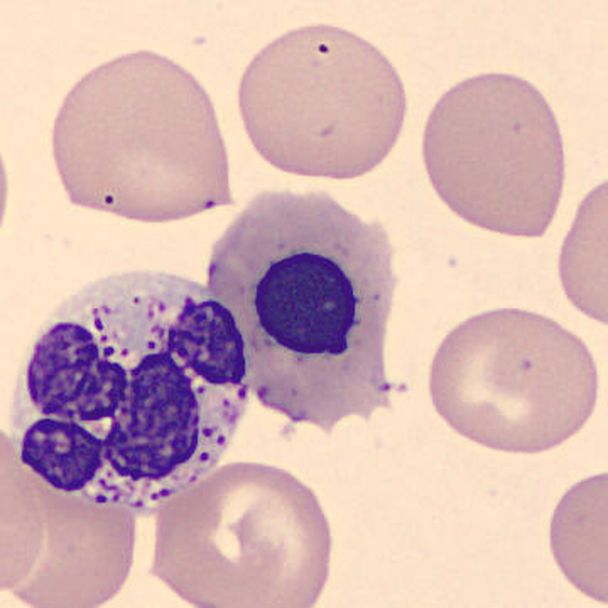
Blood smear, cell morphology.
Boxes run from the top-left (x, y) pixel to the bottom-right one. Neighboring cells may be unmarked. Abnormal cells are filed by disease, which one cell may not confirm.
Basophil: (32, 270) to (268, 498)
Erythroblast: (210, 192) to (396, 431)